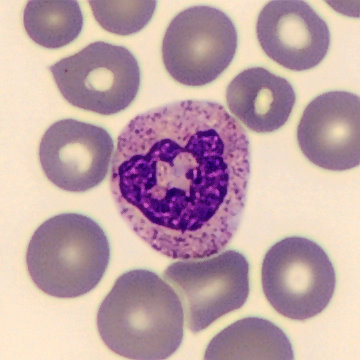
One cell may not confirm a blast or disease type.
Microscope photo of a blood film.
Classified as a neutrophil.